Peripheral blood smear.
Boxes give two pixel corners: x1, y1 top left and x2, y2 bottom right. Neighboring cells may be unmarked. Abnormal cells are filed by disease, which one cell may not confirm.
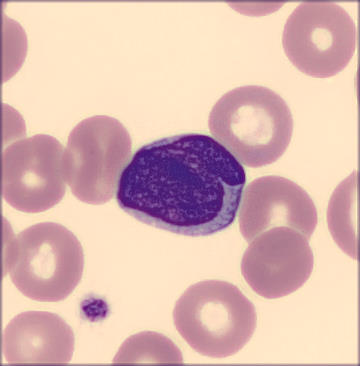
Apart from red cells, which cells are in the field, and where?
Follicular lymphoma cell: x1=116 y1=133 x2=247 y2=239